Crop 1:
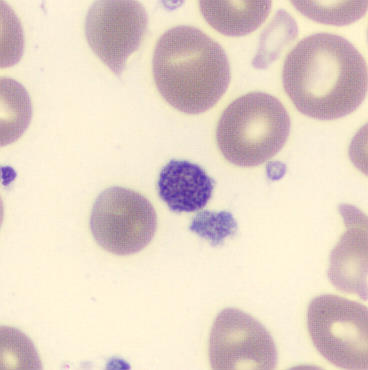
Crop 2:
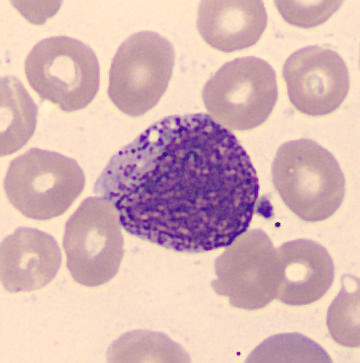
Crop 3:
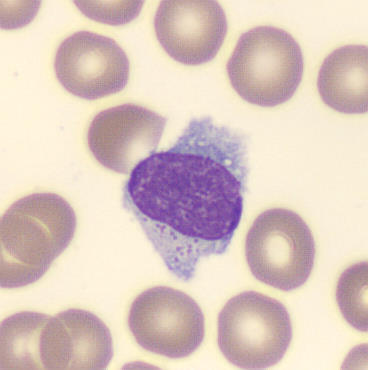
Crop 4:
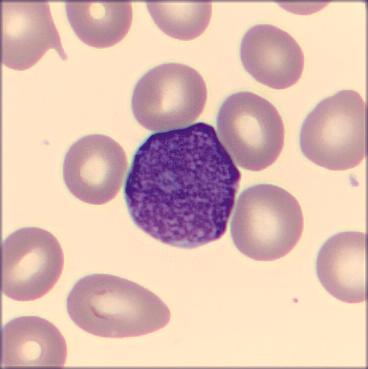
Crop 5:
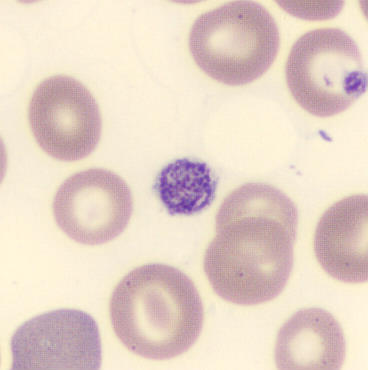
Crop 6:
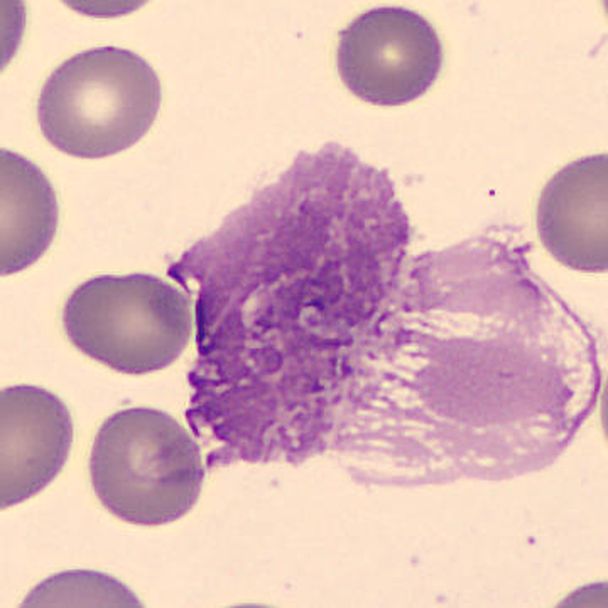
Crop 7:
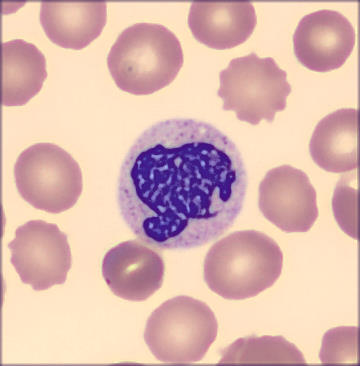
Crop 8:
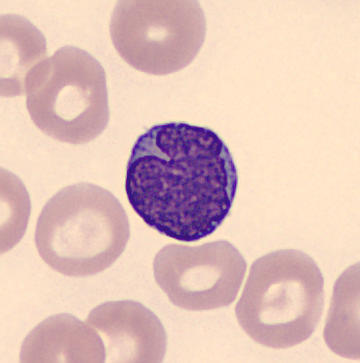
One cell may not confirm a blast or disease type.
Separate pictures from peripheral blood smears.
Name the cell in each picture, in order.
Crop 1: giant platelet
Crop 2: myelocyte
Crop 3: large granular lymphocyte
Crop 4: lymphoblast
Crop 5: giant platelet
Crop 6: lysed cell
Crop 7: neutrophil
Crop 8: lymphocyte